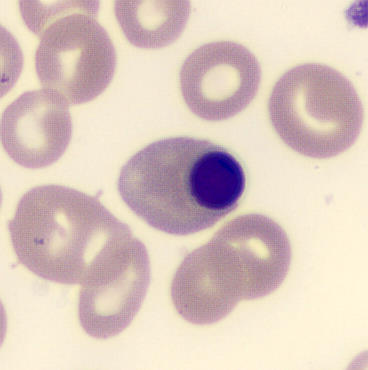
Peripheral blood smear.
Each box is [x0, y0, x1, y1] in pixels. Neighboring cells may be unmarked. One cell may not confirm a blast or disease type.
Erythroblast: [117, 132, 246, 238]